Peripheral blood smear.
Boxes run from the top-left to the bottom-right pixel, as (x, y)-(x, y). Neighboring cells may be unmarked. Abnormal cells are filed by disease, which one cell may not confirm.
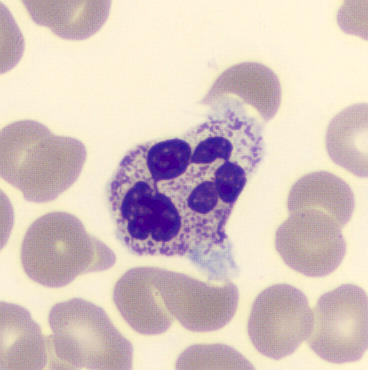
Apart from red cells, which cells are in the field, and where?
Neutrophil: (106, 113)-(265, 265)